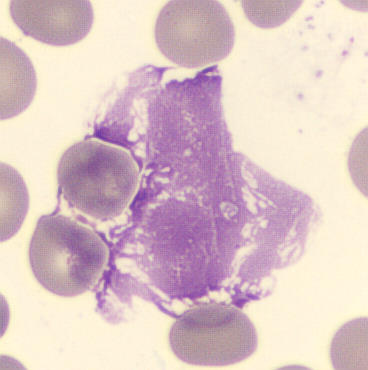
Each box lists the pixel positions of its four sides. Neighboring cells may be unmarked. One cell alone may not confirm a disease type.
Microscope photo of a blood film.
Lysed cell: left=103, top=77, right=326, bottom=329